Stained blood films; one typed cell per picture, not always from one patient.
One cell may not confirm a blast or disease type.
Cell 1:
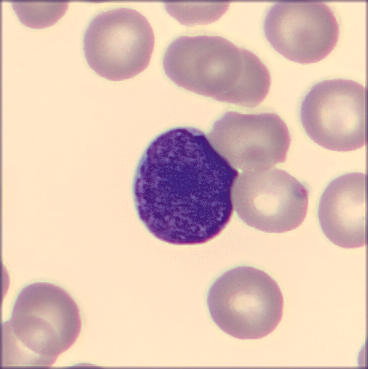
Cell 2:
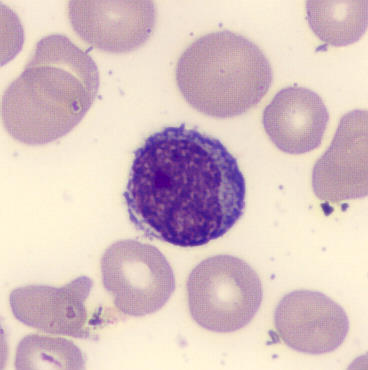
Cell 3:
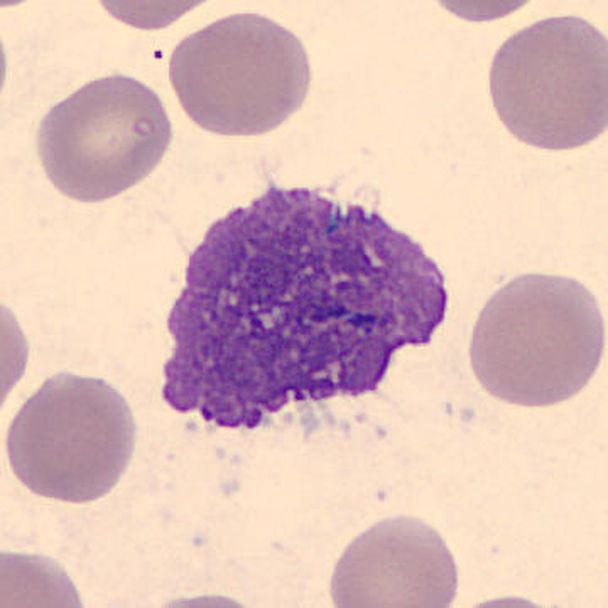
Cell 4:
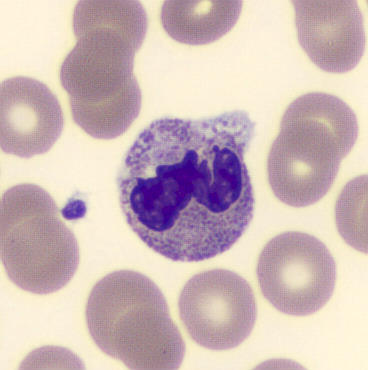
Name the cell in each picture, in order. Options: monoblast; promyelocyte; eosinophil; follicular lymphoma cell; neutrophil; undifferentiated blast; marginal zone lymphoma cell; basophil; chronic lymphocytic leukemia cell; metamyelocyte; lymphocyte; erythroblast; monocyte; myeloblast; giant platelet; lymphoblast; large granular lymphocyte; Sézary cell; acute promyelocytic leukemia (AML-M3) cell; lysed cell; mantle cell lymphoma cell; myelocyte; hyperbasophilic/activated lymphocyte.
Cell 1: lymphoblast
Cell 2: lymphoblast
Cell 3: lysed cell
Cell 4: neutrophil